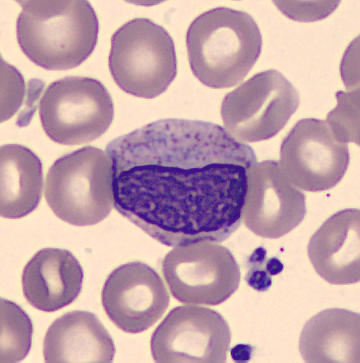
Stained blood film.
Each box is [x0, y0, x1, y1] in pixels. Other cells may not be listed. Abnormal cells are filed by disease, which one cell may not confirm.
[103, 116, 259, 248]: metamyelocyte